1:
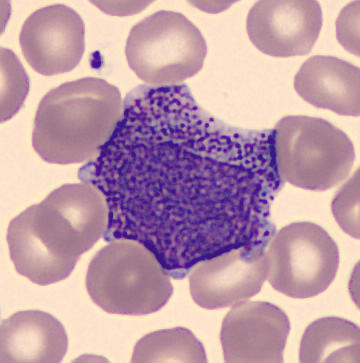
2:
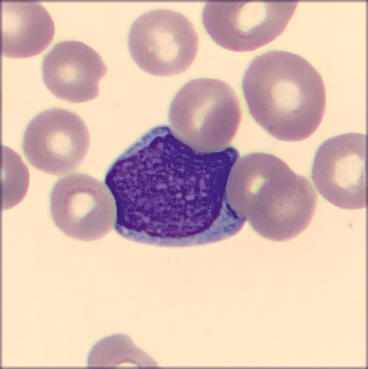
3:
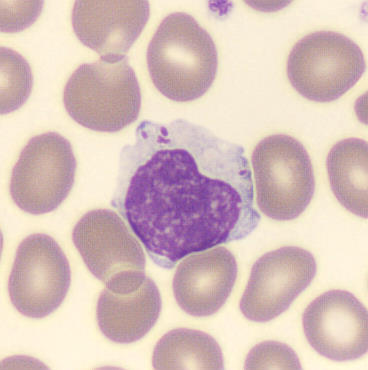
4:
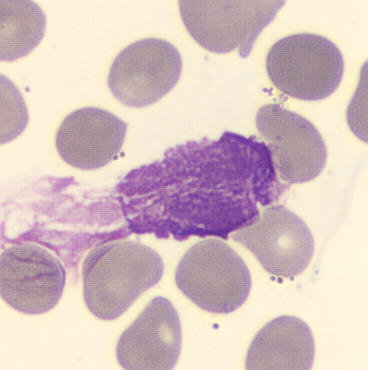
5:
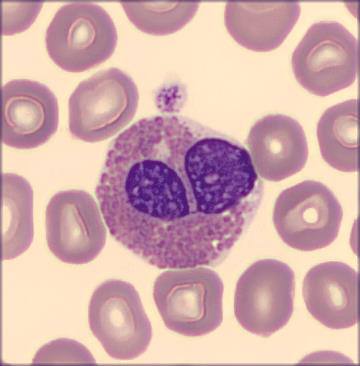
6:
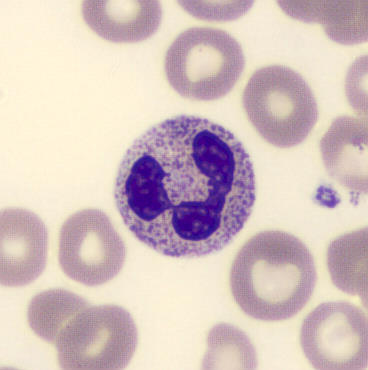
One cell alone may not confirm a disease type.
Stained blood films; one typed cell per picture, not always from one patient.
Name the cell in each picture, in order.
1: promyelocyte
2: undifferentiated blast
3: large granular lymphocyte
4: lysed cell
5: eosinophil
6: neutrophil